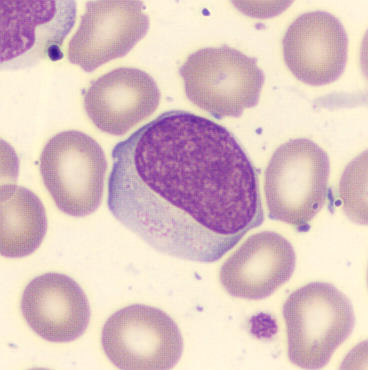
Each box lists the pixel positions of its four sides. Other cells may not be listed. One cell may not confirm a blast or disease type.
Stained blood film.
left=105, top=109, right=263, bottom=264: hyperbasophilic/activated lymphocyte